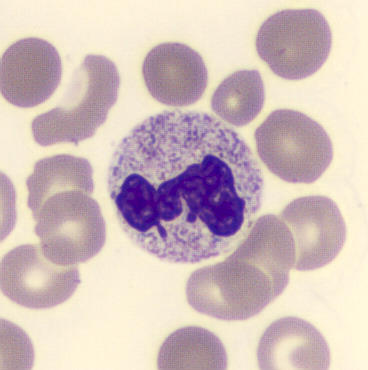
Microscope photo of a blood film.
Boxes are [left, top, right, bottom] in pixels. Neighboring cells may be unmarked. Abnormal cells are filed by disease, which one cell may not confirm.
[105, 107, 264, 266]: neutrophil